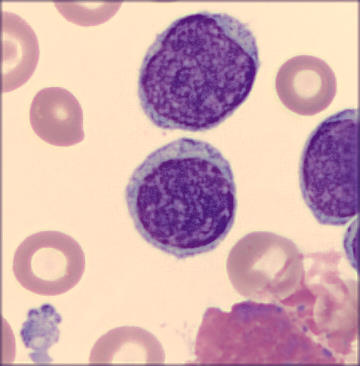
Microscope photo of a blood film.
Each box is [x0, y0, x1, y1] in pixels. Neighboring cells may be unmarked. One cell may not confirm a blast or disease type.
Chronic lymphocytic leukemia cell: [125, 135, 237, 258]
Chronic lymphocytic leukemia cell: [138, 8, 260, 135]
Lysed cell: [182, 270, 334, 365]
3 cells are marked: chronic lymphocytic leukemia cell (2) and lysed cell (1).